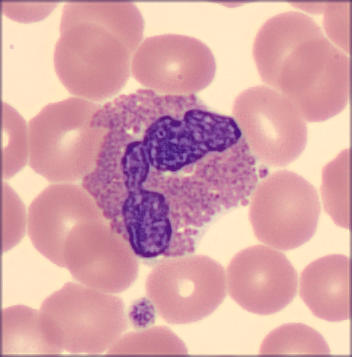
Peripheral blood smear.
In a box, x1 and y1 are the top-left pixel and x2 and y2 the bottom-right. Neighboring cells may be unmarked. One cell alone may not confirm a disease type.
x1=82 y1=86 x2=259 y2=261: eosinophil